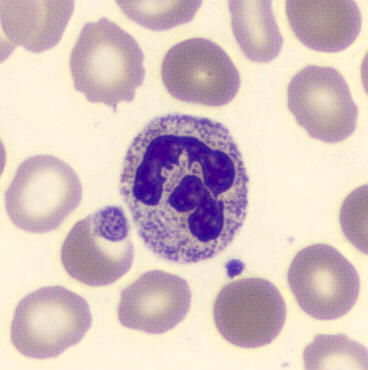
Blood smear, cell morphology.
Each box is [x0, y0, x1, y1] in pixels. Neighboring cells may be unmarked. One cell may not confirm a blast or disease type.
Neutrophil: [118, 111, 254, 266]